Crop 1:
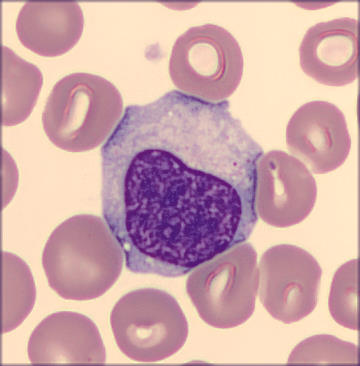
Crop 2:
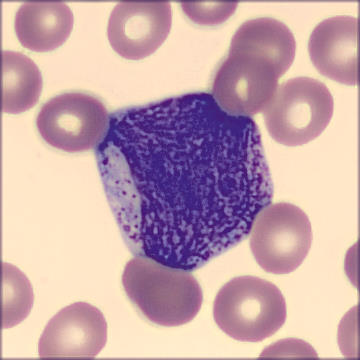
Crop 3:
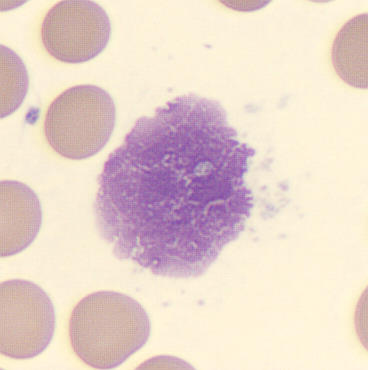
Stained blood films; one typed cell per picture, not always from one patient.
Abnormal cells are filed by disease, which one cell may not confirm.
Crop 1: hyperbasophilic/activated lymphocyte
Crop 2: promyelocyte
Crop 3: lysed cell